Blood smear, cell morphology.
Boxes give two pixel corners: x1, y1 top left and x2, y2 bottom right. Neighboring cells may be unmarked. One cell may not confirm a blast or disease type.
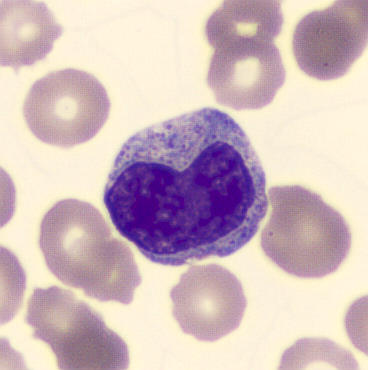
Metamyelocyte: x1=102 y1=106 x2=271 y2=267